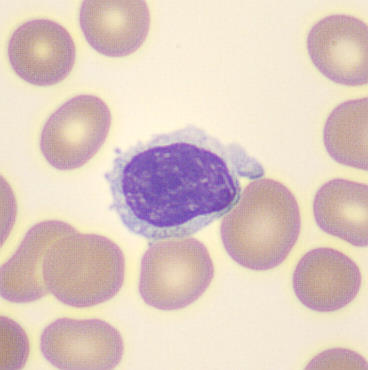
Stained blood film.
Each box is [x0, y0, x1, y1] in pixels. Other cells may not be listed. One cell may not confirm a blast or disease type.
Lymphocyte: [105, 122, 245, 243]